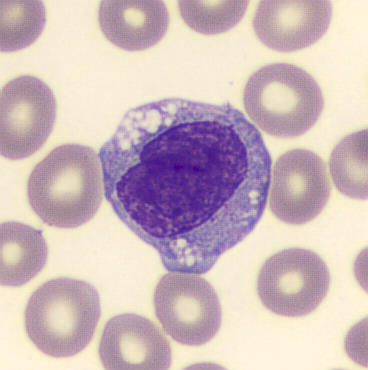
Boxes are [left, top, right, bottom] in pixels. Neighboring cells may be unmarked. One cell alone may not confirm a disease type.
Stained blood film.
Monocyte: [95, 93, 275, 277]